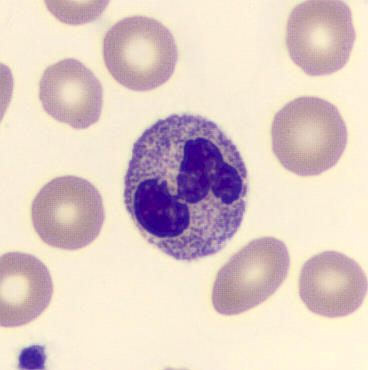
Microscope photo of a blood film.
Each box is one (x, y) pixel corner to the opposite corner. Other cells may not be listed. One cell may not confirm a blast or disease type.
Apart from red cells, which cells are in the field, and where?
Neutrophil: (122, 109) to (253, 264)